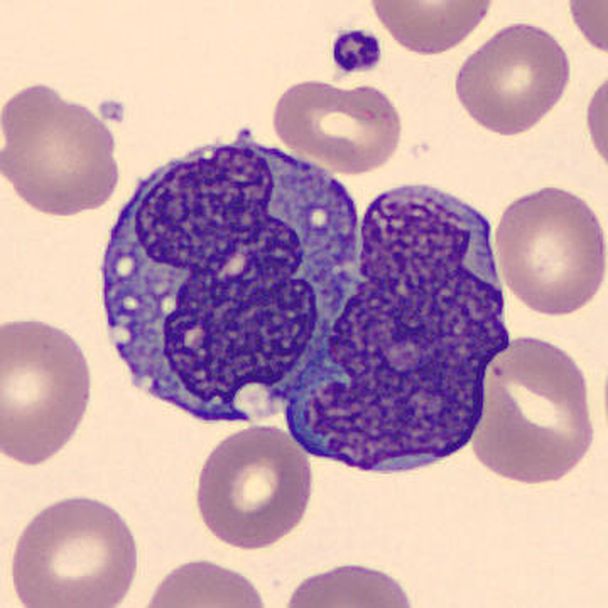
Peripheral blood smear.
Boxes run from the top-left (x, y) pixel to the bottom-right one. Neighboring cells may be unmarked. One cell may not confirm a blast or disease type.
(77, 152) to (313, 344): monoblast
(314, 142) to (608, 472): monoblast